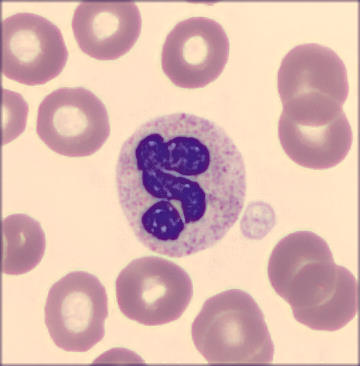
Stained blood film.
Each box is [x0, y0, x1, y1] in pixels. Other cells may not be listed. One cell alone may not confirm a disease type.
Neutrophil: [113, 111, 248, 259]